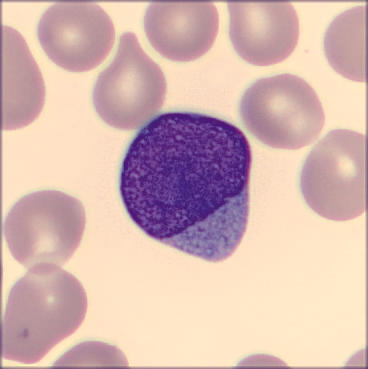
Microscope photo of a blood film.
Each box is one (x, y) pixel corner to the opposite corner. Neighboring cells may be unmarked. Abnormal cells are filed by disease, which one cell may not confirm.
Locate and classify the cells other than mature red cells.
Lymphocyte: (116, 106) to (254, 261)